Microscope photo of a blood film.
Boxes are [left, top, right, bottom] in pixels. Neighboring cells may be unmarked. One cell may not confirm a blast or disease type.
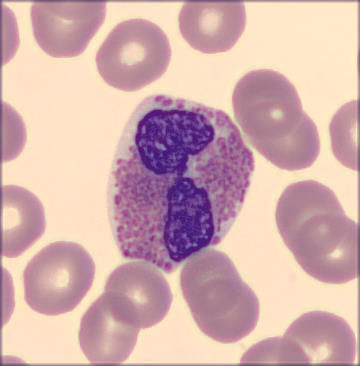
[103, 91, 254, 274]: eosinophil